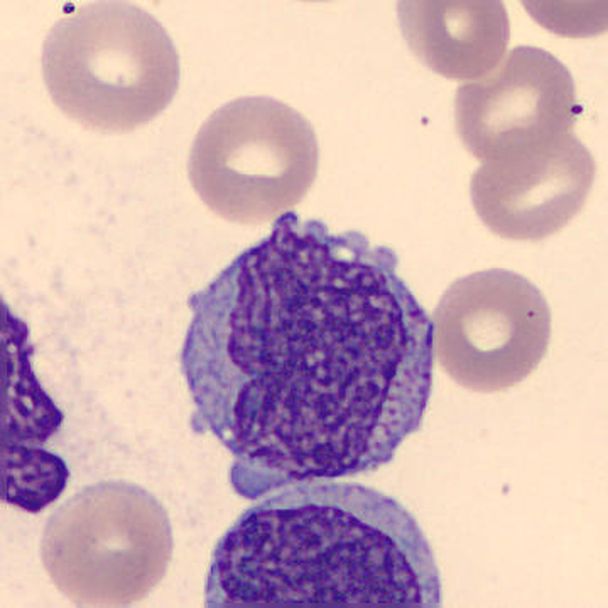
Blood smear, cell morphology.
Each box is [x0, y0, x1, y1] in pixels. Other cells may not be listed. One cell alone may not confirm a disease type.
Monoblast: [177, 209, 437, 498]
Monoblast: [199, 472, 444, 607]